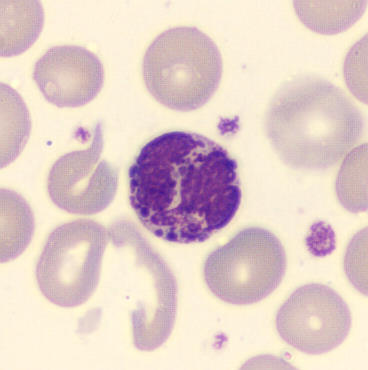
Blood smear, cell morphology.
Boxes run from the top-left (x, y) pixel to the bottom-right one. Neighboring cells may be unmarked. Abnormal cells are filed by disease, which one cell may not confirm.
Basophil: (126, 127) to (243, 246)